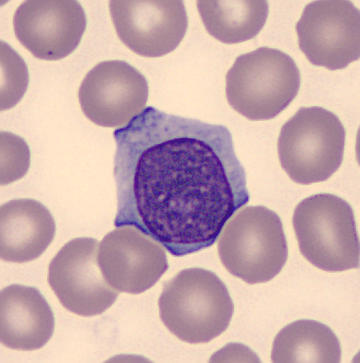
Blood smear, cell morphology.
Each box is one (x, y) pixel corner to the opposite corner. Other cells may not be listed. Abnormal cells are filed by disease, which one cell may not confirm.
(111, 102) to (247, 256): hyperbasophilic/activated lymphocyte